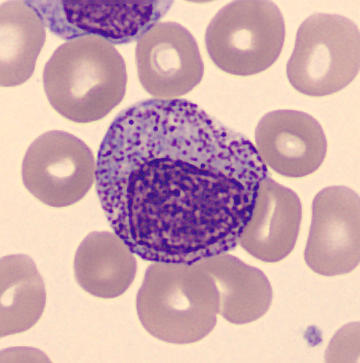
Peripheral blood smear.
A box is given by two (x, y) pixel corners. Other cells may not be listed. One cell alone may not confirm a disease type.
Promyelocyte: (94, 94)-(267, 265)